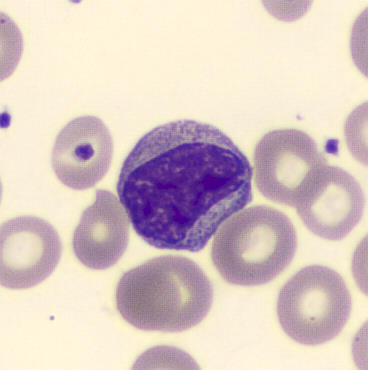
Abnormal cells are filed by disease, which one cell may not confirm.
Stained blood film.
Myelocyte.